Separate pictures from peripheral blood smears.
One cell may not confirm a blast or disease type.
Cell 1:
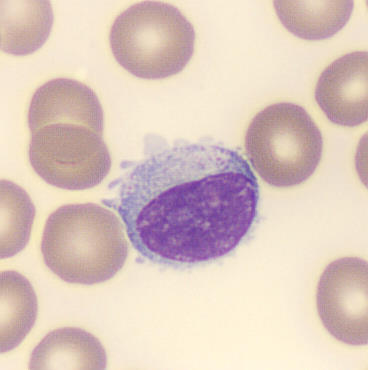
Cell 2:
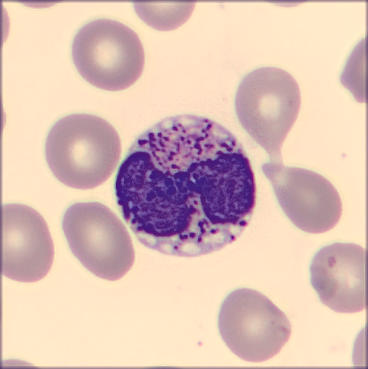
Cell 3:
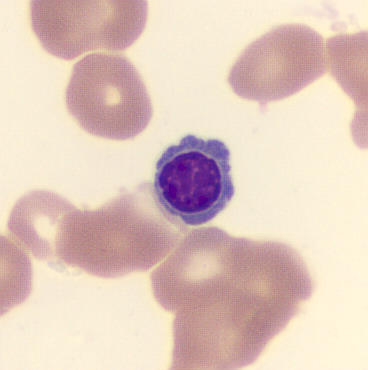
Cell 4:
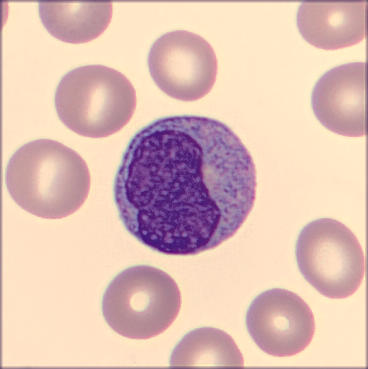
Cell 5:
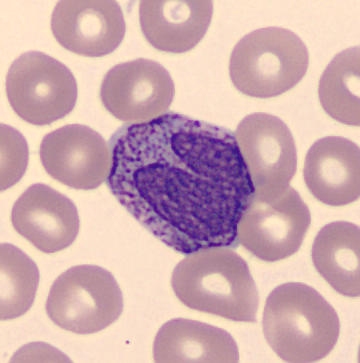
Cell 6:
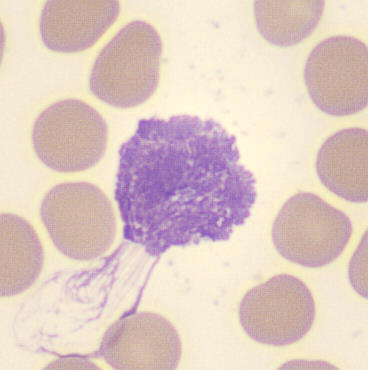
Cell 1: large granular lymphocyte
Cell 2: basophil
Cell 3: erythroblast
Cell 4: monocyte
Cell 5: metamyelocyte
Cell 6: lysed cell